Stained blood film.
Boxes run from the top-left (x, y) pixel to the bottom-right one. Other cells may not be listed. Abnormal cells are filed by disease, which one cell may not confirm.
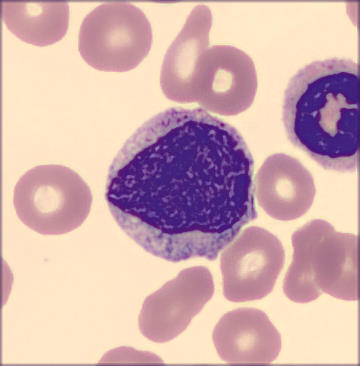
Myelocyte: (102, 105) to (255, 264)
Neutrophil: (272, 47) to (360, 173)